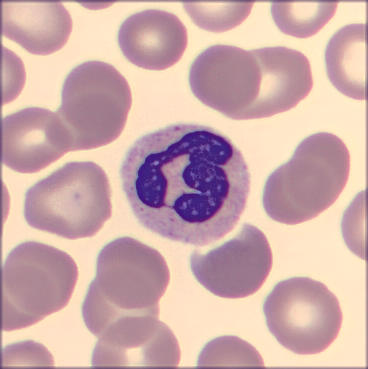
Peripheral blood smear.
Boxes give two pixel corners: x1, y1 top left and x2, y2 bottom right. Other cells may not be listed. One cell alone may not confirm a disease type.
x1=121 y1=121 x2=251 y2=247: neutrophil